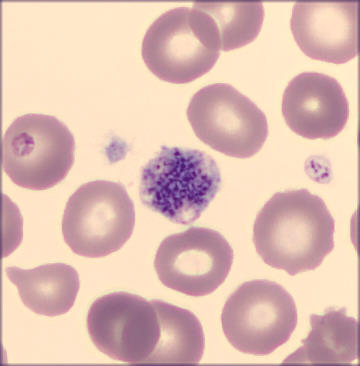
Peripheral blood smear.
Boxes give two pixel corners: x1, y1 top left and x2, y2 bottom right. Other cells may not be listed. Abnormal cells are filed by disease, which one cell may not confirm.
Giant platelet: x1=136 y1=145 x2=223 y2=224